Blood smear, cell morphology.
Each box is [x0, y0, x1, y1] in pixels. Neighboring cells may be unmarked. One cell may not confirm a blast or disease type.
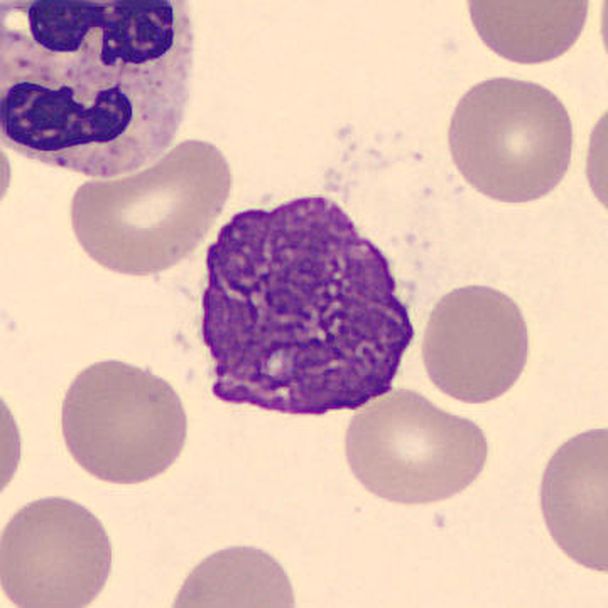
Neutrophil: [8, 9, 308, 209]
Lysed cell: [200, 193, 415, 420]